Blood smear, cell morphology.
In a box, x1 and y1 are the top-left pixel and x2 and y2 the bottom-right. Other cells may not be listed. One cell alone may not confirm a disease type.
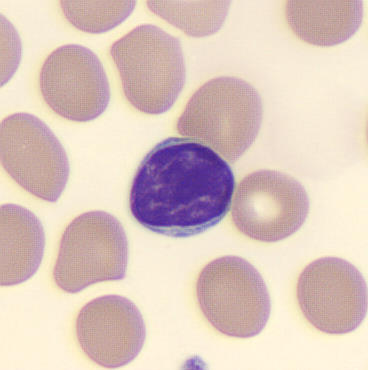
Chronic lymphocytic leukemia cell: x1=127 y1=136 x2=236 y2=241